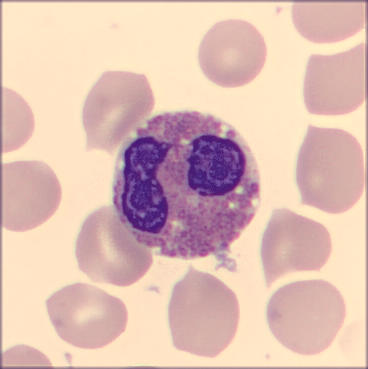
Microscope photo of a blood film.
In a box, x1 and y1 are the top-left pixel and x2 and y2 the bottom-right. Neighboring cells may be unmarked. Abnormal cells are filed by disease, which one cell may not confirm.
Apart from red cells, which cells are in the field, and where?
Eosinophil: x1=111 y1=108 x2=261 y2=261